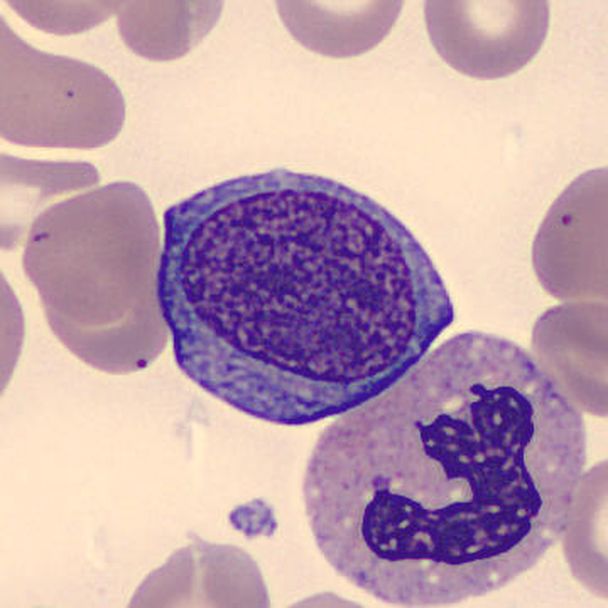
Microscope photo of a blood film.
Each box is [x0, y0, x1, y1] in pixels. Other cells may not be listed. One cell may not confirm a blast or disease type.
Monoblast: [153, 162, 455, 428]
Neutrophil: [285, 320, 597, 604]